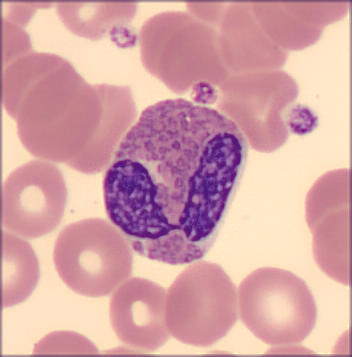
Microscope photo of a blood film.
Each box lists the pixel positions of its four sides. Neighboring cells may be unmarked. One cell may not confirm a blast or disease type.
left=100, top=98, right=247, bottom=266: eosinophil